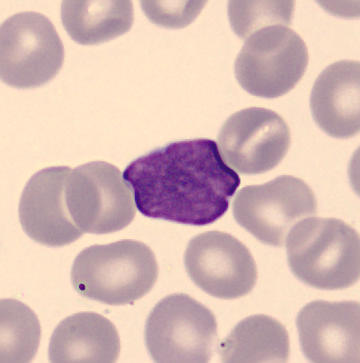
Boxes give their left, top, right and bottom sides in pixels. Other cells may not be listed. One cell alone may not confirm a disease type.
Peripheral blood smear.
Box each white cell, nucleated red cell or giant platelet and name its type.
Follicular lymphoma cell: left=123, top=135, right=238, bottom=227